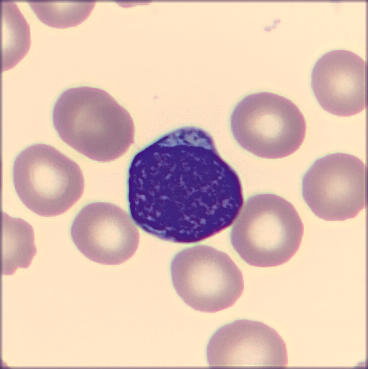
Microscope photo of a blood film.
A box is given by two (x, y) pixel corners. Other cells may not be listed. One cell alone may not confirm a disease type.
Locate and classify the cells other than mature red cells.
Lymphoblast: (126, 124)-(242, 247)